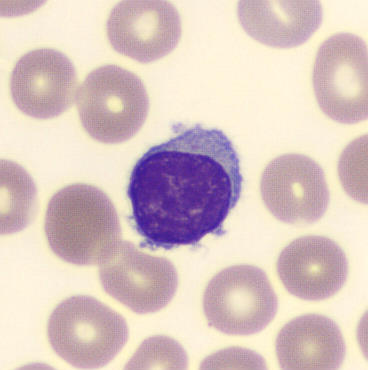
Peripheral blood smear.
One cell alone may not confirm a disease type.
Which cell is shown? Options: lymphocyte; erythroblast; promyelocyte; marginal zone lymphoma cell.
The cell is a marginal zone lymphoma cell.